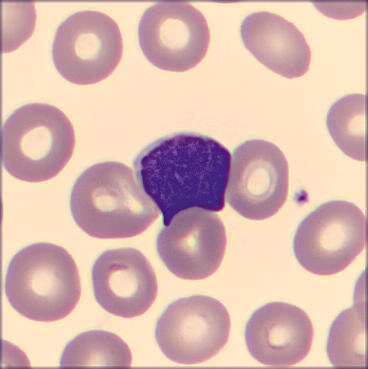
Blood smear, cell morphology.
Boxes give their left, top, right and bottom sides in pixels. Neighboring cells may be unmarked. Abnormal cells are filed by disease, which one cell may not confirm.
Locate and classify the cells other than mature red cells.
Follicular lymphoma cell: left=133, top=130, right=231, bottom=227